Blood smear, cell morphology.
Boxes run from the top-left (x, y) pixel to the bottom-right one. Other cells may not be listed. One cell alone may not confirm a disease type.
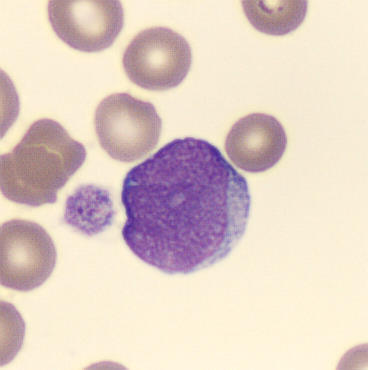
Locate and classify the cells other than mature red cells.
Undifferentiated blast: (119, 135) to (255, 278)